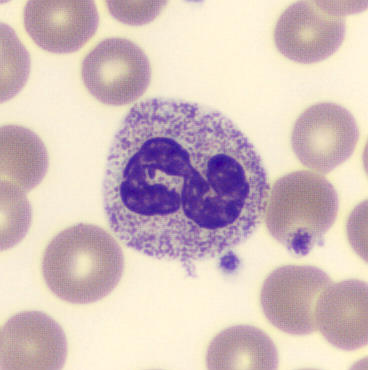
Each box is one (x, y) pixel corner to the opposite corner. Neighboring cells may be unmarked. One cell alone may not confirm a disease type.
Peripheral blood smear.
(98, 94) to (271, 265): neutrophil